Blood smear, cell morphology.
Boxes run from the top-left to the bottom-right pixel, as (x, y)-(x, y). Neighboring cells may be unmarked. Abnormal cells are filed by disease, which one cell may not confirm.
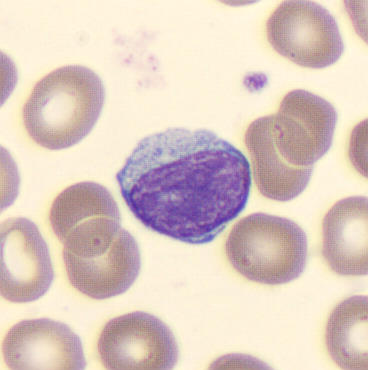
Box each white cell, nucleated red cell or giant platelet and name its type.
Chronic lymphocytic leukemia cell: (115, 123)-(252, 247)